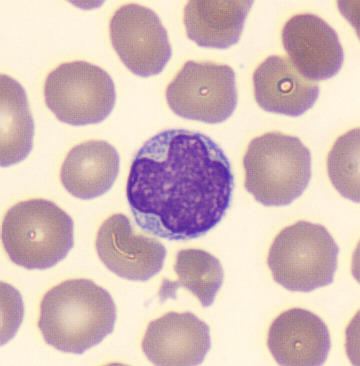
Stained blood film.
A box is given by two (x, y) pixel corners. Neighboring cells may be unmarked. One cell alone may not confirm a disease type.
Monocyte: (124, 124)-(236, 243)